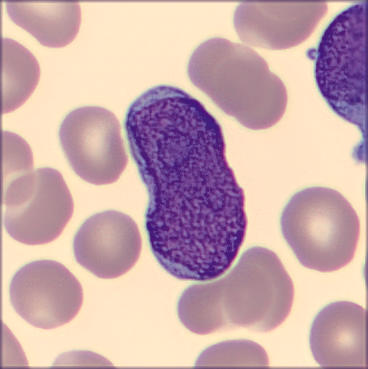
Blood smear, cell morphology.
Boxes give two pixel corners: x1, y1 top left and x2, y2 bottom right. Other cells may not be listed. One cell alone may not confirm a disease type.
x1=122 y1=84 x2=248 y2=279: myeloblast